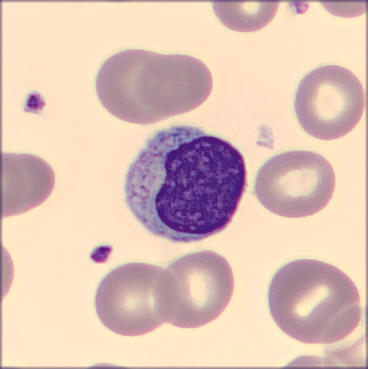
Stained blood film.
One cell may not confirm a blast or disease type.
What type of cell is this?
This is a large granular lymphocyte.